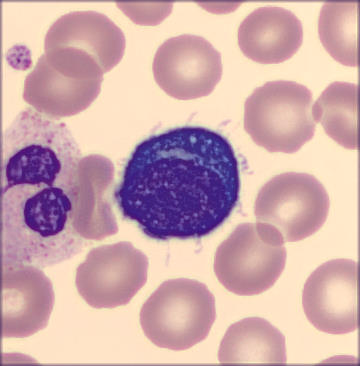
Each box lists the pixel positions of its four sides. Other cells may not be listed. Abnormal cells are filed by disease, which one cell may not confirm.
Microscope photo of a blood film.
left=1, top=107, right=85, bottom=272: neutrophil
left=116, top=123, right=241, bottom=242: hyperbasophilic/activated lymphocyte